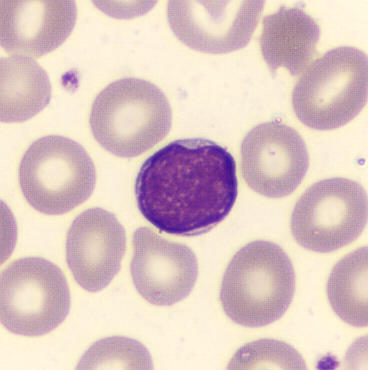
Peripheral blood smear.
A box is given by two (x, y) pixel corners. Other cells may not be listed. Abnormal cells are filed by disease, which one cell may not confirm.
Lymphocyte: (132, 132)-(236, 236)